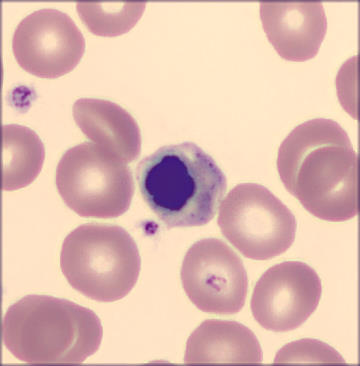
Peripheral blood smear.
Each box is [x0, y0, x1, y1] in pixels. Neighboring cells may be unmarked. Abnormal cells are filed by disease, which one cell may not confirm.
Erythroblast: [136, 139, 226, 227]